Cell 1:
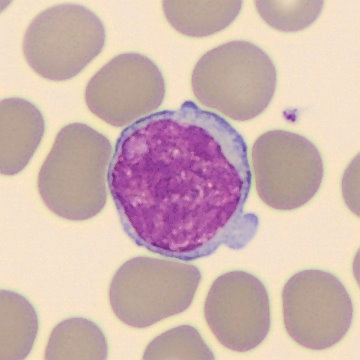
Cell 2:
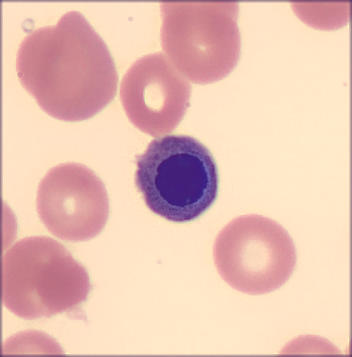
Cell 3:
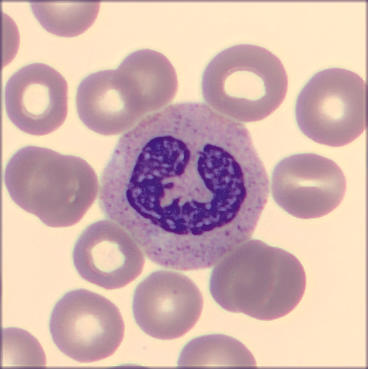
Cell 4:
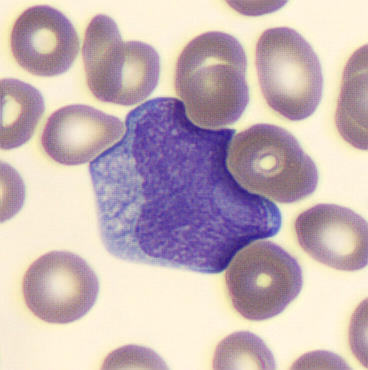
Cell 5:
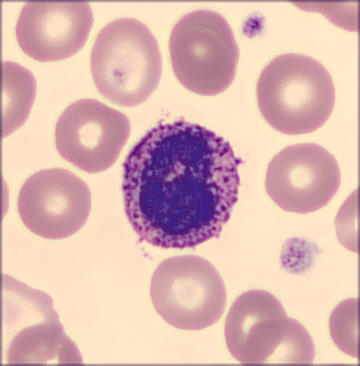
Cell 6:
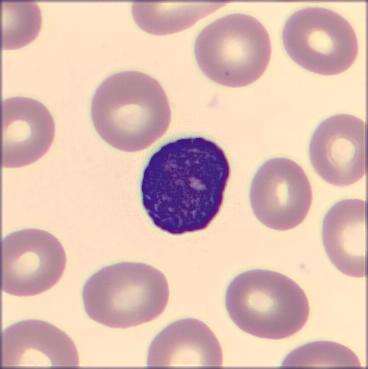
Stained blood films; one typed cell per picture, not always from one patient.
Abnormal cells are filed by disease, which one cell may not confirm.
Cell 1: chronic lymphocytic leukemia cell
Cell 2: erythroblast
Cell 3: neutrophil
Cell 4: undifferentiated blast
Cell 5: basophil
Cell 6: lymphoblast